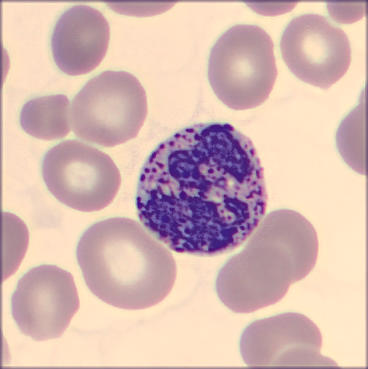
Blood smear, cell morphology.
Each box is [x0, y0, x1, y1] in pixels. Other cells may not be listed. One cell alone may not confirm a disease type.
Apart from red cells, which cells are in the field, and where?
Basophil: [132, 119, 268, 258]